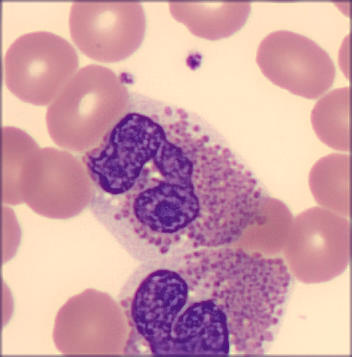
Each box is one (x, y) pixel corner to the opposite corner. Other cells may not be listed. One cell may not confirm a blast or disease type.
Peripheral blood smear.
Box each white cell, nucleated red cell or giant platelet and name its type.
Eosinophil: (83, 92) to (262, 270)
Eosinophil: (117, 236) to (288, 357)